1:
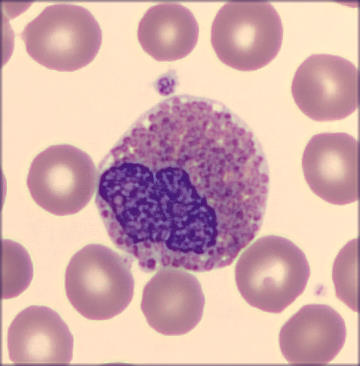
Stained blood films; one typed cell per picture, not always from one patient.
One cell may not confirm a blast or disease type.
Eosinophil.
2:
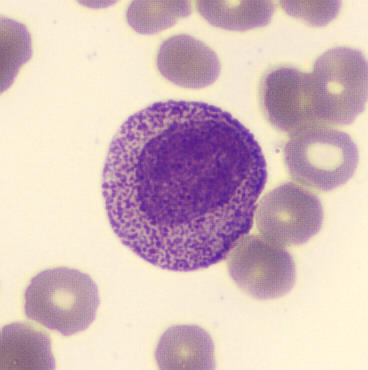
Myelocyte.
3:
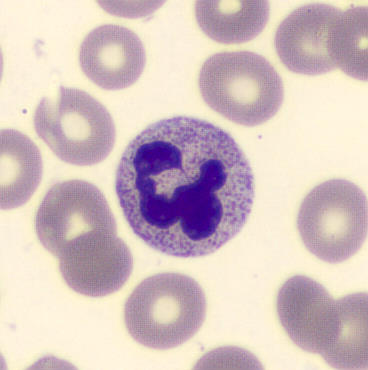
Neutrophil.
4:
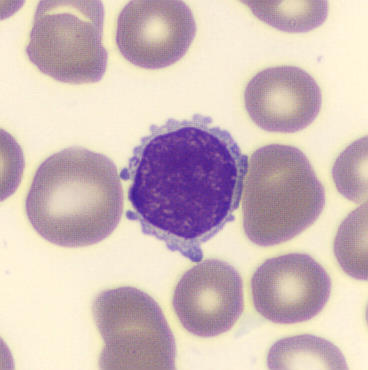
Lymphocyte.
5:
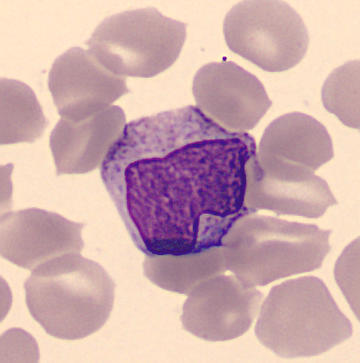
Metamyelocyte.
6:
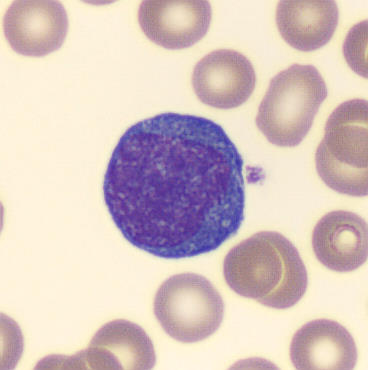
Hyperbasophilic/activated lymphocyte.
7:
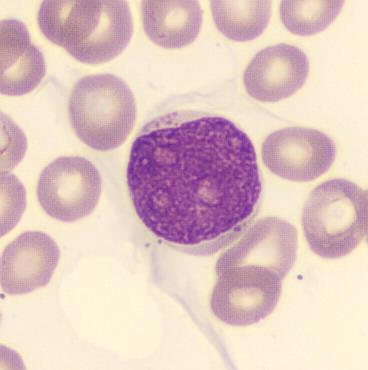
Lymphoblast.
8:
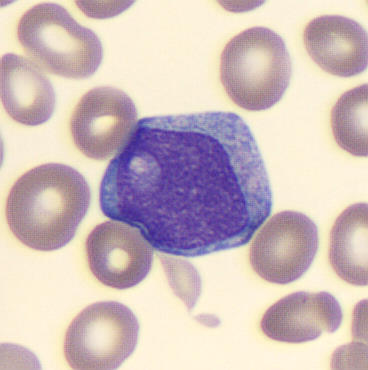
Undifferentiated blast.